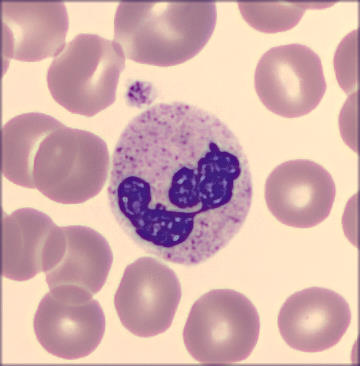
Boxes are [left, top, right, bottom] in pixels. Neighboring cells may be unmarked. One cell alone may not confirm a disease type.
Blood smear, cell morphology.
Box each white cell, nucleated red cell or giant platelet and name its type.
Neutrophil: [107, 101, 254, 267]